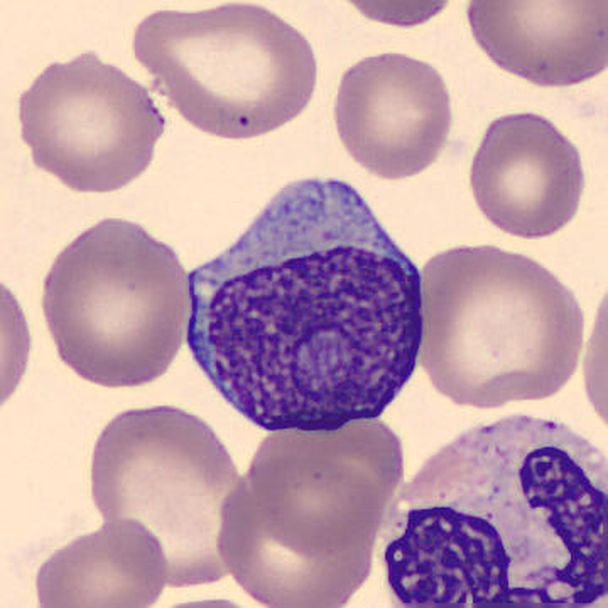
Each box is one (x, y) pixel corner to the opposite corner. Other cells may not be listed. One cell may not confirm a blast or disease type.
Stained blood film.
Myeloblast: (185, 172) to (422, 432)